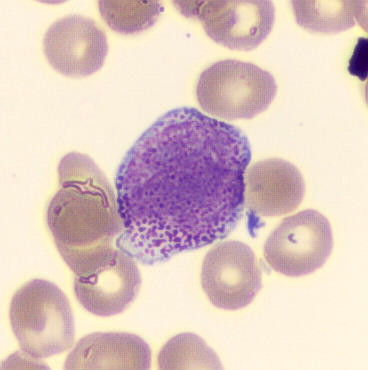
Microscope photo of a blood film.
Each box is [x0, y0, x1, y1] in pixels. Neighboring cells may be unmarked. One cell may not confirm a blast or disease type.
[111, 103, 253, 265]: acute promyelocytic leukemia (AML-M3) cell